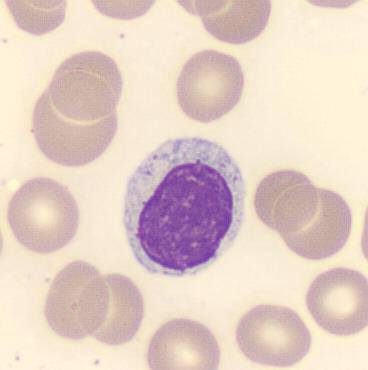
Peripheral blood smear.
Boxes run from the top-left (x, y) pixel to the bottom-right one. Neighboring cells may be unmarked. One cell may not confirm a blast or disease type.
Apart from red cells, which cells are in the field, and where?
Large granular lymphocyte: (120, 133) to (248, 282)